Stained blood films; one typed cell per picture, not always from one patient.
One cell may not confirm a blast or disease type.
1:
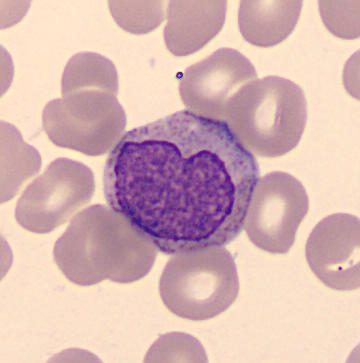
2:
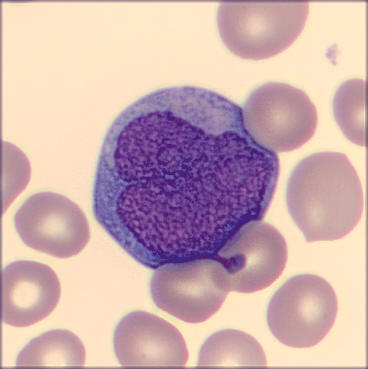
1: monocyte
2: myeloblast